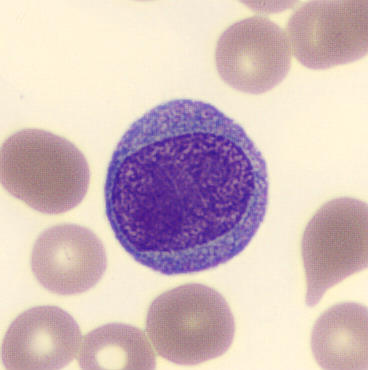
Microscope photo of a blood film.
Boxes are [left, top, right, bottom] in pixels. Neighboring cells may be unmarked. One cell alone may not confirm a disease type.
[100, 97, 273, 277]: monoblast